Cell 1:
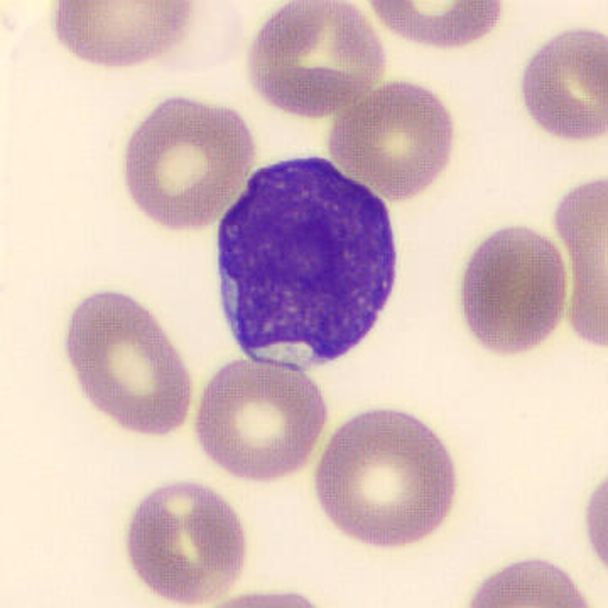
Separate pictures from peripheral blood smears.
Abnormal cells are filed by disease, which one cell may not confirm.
Myeloblast.
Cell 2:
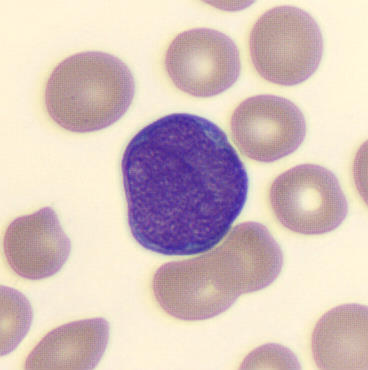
Undifferentiated blast.
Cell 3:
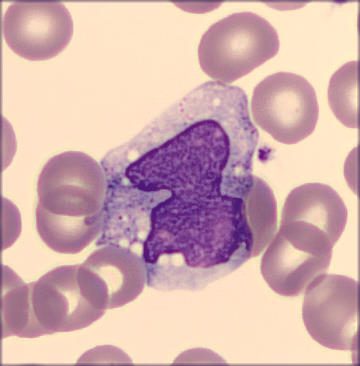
Monocyte.